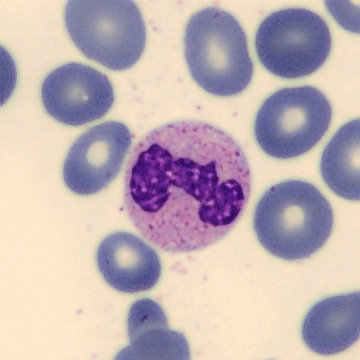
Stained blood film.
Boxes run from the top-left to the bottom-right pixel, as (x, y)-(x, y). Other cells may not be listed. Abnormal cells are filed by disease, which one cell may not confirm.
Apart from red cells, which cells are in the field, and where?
Neutrophil: (121, 117)-(254, 255)